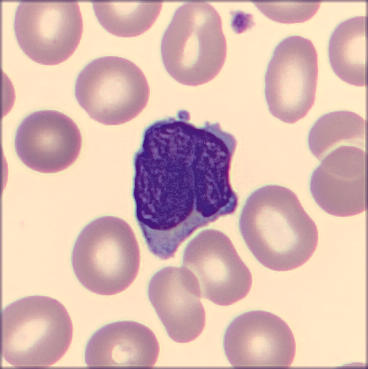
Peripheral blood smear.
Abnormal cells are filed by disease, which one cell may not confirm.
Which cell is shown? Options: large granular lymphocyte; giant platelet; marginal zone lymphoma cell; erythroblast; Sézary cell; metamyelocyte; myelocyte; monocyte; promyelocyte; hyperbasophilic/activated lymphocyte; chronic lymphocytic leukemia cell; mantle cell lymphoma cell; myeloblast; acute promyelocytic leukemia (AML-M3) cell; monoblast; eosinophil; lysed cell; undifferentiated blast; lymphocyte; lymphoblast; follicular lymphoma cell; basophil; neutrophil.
Sézary cell.